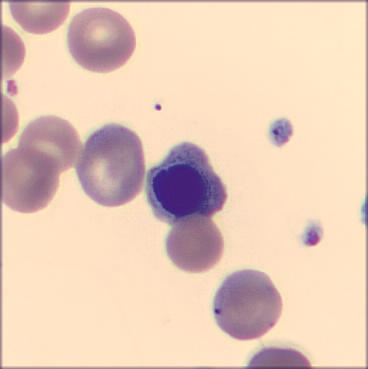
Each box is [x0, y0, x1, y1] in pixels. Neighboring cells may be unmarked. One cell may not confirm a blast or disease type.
Microscope photo of a blood film.
[145, 139, 225, 224]: erythroblast